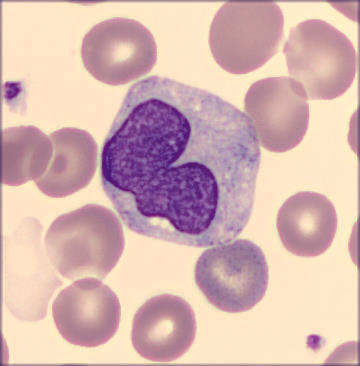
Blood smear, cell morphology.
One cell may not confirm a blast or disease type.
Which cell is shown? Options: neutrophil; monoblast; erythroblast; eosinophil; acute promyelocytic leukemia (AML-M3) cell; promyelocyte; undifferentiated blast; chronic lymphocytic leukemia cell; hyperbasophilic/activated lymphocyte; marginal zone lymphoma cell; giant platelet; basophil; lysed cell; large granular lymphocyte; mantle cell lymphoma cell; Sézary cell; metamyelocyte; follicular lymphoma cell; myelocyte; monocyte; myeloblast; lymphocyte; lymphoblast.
Monocyte.